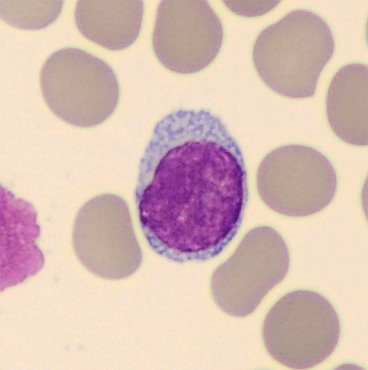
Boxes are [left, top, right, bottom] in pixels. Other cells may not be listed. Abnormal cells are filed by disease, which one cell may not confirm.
Blood smear, cell morphology.
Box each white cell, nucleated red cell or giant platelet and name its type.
Chronic lymphocytic leukemia cell: [0, 177, 45, 297]
Chronic lymphocytic leukemia cell: [131, 105, 251, 266]